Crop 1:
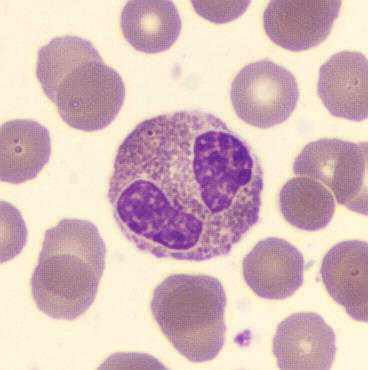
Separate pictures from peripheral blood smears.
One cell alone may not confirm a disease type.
Eosinophil.
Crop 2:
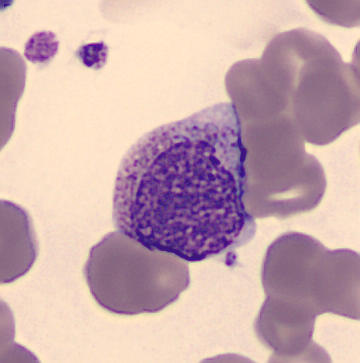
Myelocyte.